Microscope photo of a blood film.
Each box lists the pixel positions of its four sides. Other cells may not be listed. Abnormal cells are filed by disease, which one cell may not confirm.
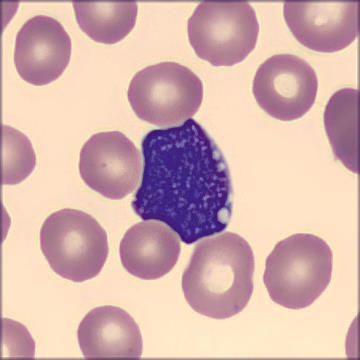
left=131, top=115, right=235, bottom=244: lymphoblast